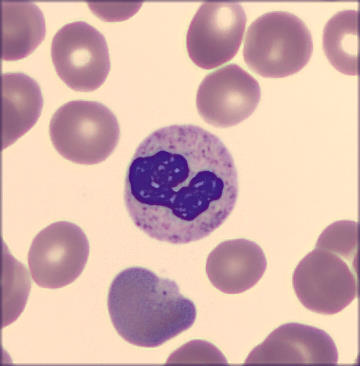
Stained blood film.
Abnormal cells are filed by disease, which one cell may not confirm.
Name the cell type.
Neutrophil.